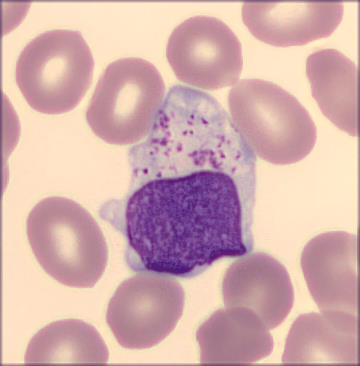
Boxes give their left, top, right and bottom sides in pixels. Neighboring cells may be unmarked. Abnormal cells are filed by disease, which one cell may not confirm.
Blood smear, cell morphology.
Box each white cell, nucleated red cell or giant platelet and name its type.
Large granular lymphocyte: left=121, top=84, right=256, bottom=282